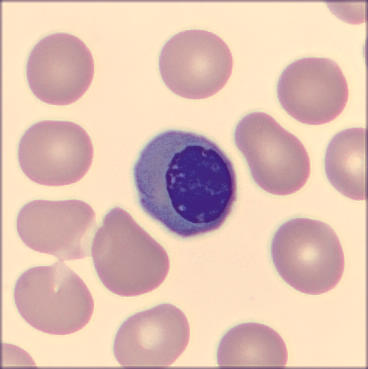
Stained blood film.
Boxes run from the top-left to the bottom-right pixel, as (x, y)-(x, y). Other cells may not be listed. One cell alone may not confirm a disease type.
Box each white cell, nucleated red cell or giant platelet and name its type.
Erythroblast: (132, 125)-(236, 239)